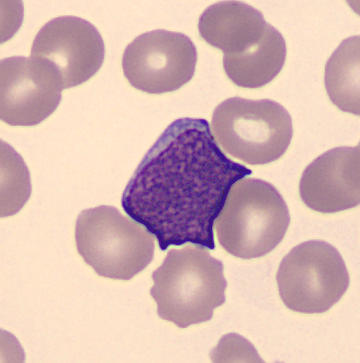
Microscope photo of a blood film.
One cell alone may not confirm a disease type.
Undifferentiated blast.